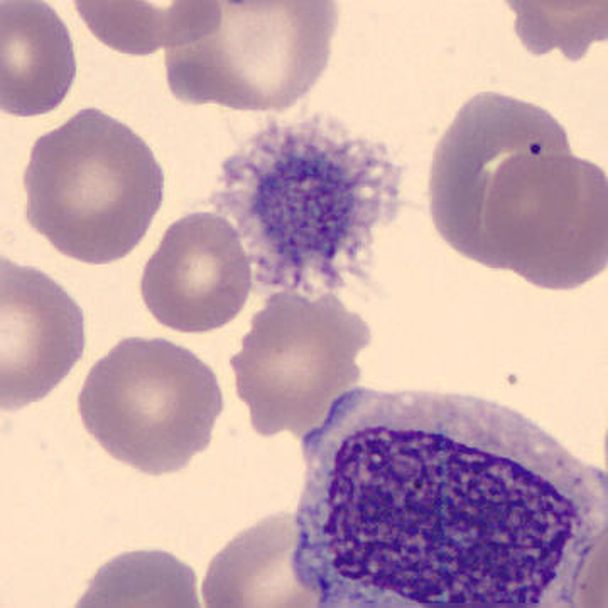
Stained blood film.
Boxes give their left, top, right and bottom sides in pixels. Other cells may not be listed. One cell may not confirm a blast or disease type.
left=215, top=113, right=401, bottom=296: giant platelet
left=269, top=412, right=577, bottom=608: myelocyte